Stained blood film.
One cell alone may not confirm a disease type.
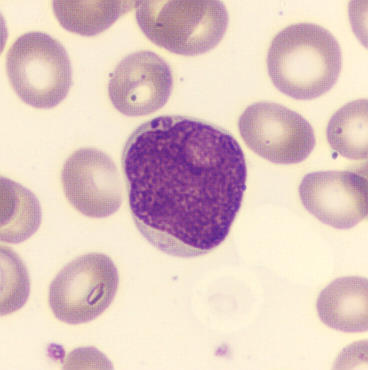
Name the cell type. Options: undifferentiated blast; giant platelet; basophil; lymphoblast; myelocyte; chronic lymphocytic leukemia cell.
The cell is a lymphoblast.